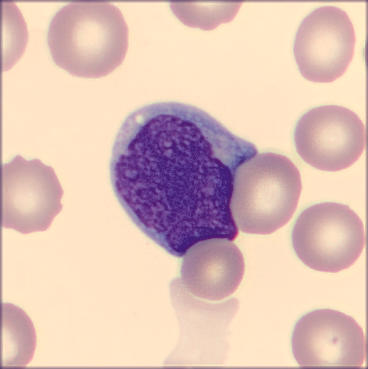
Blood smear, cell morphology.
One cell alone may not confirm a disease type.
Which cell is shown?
The cell is a hyperbasophilic/activated lymphocyte.